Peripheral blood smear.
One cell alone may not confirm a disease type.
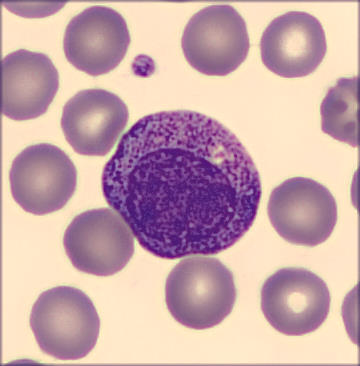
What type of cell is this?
This is a myelocyte.